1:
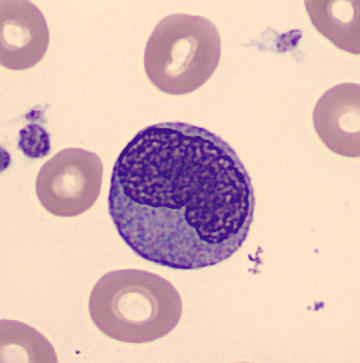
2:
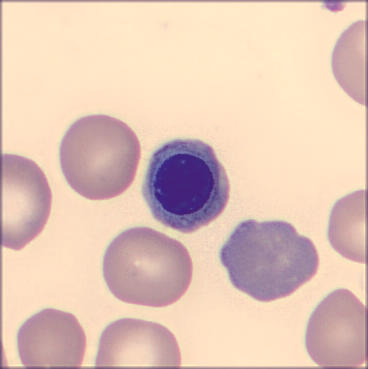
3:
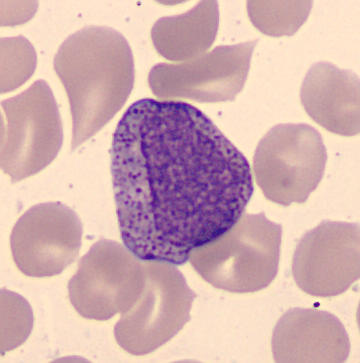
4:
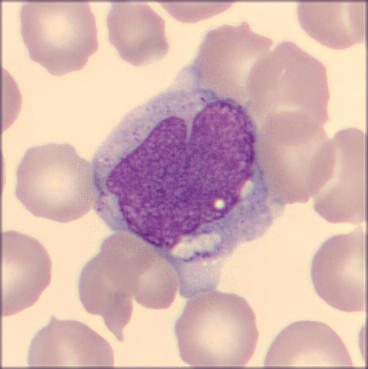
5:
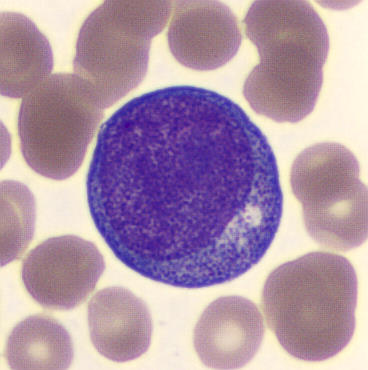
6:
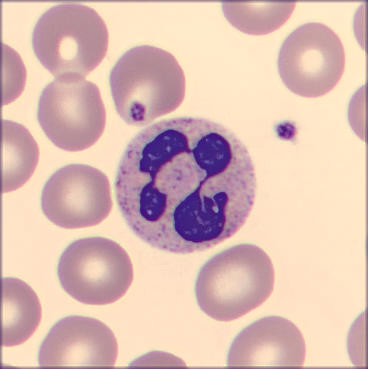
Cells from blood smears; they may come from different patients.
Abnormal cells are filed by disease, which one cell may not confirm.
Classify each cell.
1: monoblast
2: erythroblast
3: myelocyte
4: monocyte
5: monoblast
6: neutrophil